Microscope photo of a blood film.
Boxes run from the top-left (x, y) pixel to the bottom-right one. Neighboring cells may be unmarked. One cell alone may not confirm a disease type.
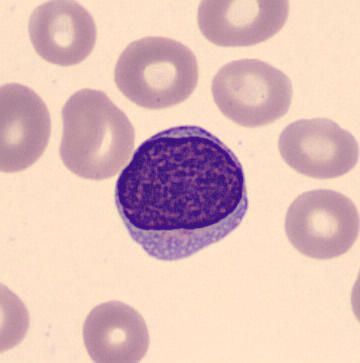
(113, 121) to (250, 263): lymphocyte